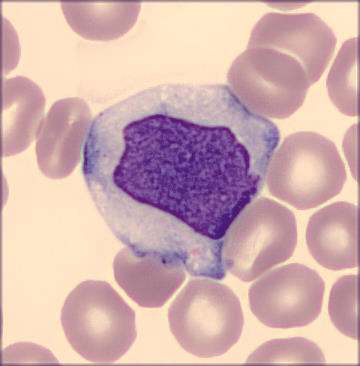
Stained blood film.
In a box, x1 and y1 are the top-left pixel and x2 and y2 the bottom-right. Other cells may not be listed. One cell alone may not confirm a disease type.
x1=81 y1=79 x2=272 y2=297: monocyte